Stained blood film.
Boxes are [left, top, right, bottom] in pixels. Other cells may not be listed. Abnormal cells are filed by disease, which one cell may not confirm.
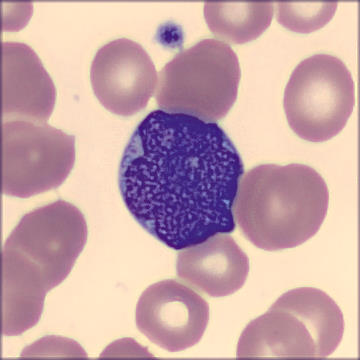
[117, 107, 244, 250]: undifferentiated blast